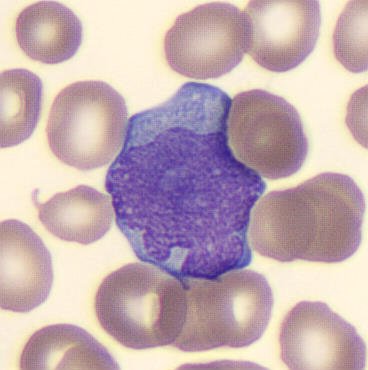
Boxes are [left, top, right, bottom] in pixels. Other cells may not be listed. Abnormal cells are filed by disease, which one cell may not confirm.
Blood smear, cell morphology.
[101, 76, 264, 290]: undifferentiated blast